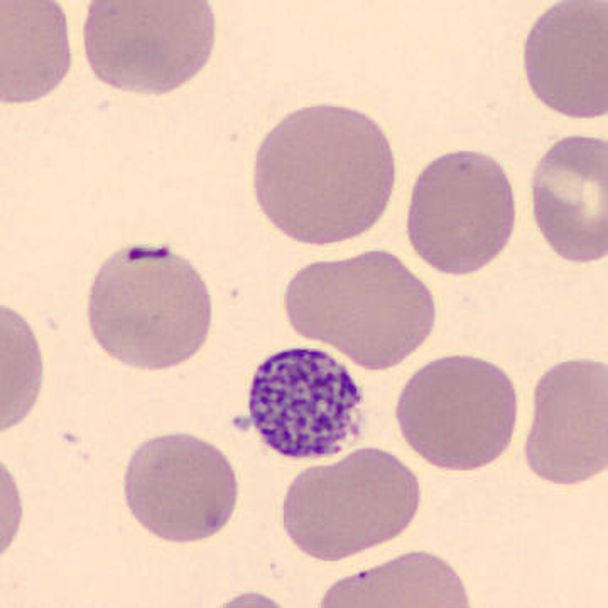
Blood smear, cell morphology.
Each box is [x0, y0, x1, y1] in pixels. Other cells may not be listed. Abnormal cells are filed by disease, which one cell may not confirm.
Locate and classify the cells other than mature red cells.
Giant platelet: [244, 344, 364, 458]